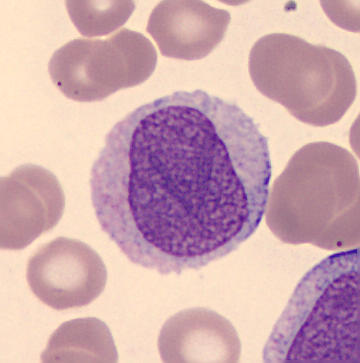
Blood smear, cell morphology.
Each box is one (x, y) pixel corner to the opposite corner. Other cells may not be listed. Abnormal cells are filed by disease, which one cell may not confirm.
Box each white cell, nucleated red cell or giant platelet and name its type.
Monoblast: (88, 87) to (268, 276)
Monoblast: (261, 245) to (360, 362)